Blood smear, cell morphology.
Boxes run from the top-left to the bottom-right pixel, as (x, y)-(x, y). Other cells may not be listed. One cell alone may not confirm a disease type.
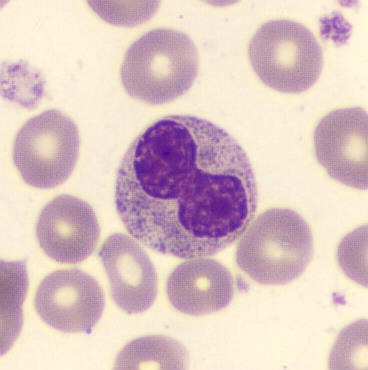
Metamyelocyte: (112, 112)-(260, 261)